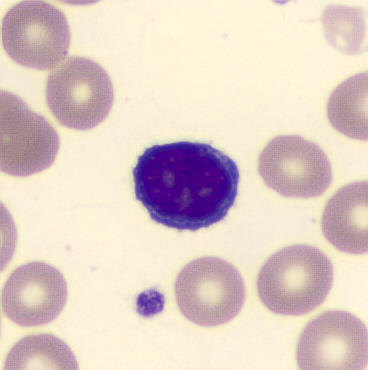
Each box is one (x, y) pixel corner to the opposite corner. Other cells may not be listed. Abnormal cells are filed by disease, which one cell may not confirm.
Blood smear, cell morphology.
(130, 135) to (242, 233): lymphocyte